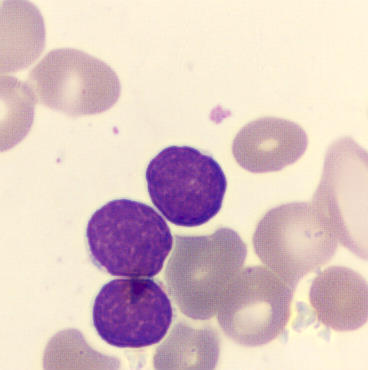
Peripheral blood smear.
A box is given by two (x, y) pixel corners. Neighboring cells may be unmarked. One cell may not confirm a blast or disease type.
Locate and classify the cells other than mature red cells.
Follicular lymphoma cell: (84, 195)-(172, 278)
Follicular lymphoma cell: (89, 276)-(175, 349)
Follicular lymphoma cell: (144, 142)-(228, 227)
3 cells are marked: follicular lymphoma cell (3).